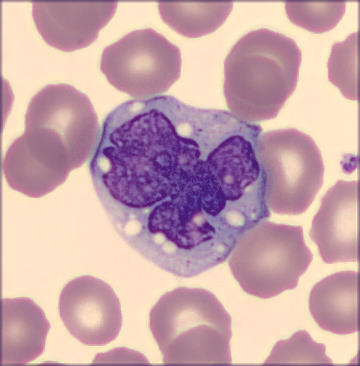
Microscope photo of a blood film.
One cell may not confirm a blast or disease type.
Monocyte.